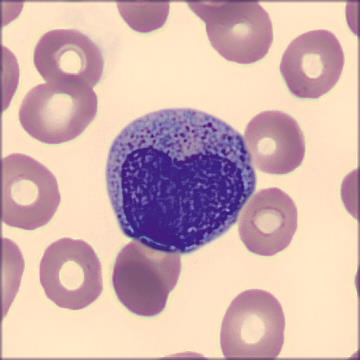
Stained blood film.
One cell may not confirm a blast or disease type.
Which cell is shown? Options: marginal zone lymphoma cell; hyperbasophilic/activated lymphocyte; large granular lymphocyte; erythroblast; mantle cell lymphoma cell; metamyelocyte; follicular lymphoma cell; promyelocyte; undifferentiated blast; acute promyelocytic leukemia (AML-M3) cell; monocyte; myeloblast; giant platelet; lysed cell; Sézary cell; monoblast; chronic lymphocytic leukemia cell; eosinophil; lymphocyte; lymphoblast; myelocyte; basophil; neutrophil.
Acute promyelocytic leukemia (AML-M3) cell.